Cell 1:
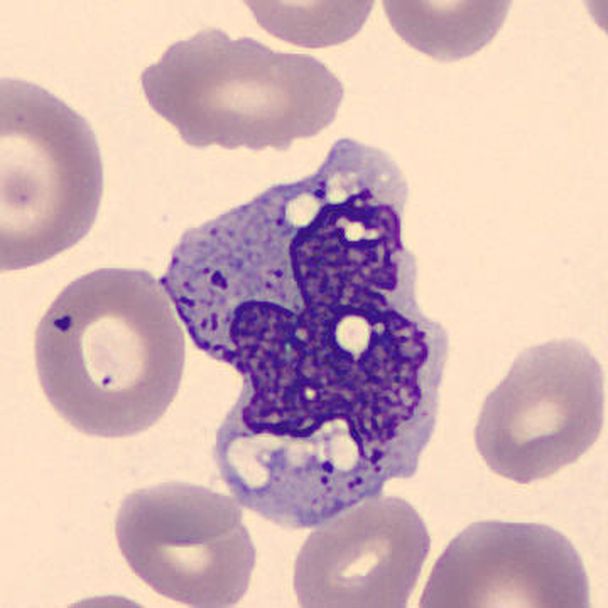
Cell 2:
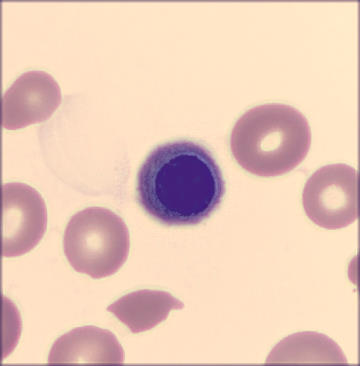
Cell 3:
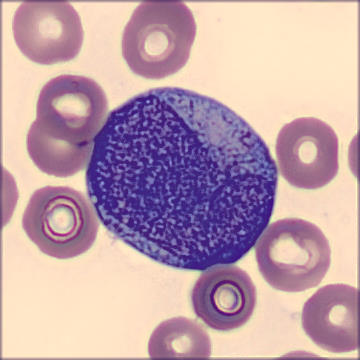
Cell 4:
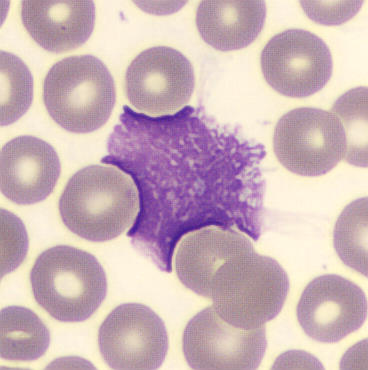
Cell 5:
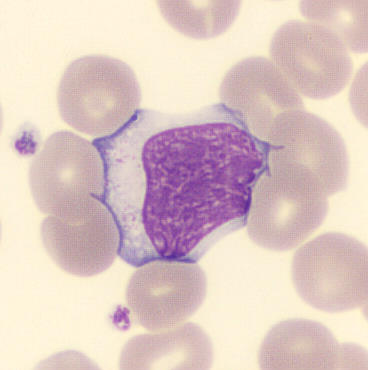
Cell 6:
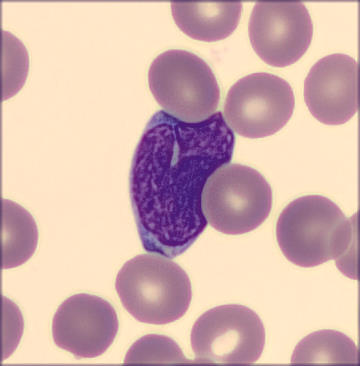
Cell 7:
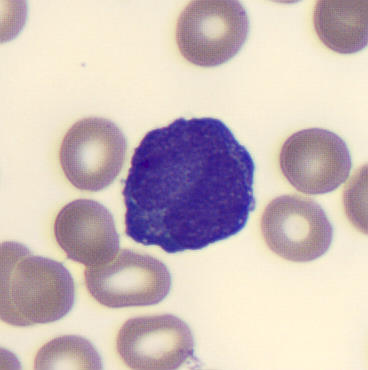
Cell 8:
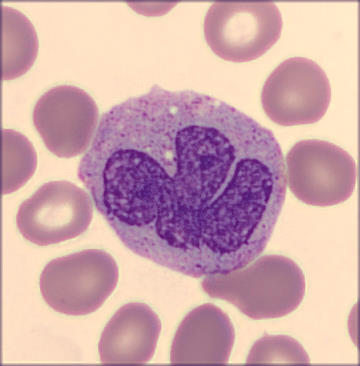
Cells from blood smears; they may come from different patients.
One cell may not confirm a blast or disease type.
Cell 1: monocyte
Cell 2: erythroblast
Cell 3: acute promyelocytic leukemia (AML-M3) cell
Cell 4: lysed cell
Cell 5: hyperbasophilic/activated lymphocyte
Cell 6: follicular lymphoma cell
Cell 7: acute promyelocytic leukemia (AML-M3) cell
Cell 8: monocyte